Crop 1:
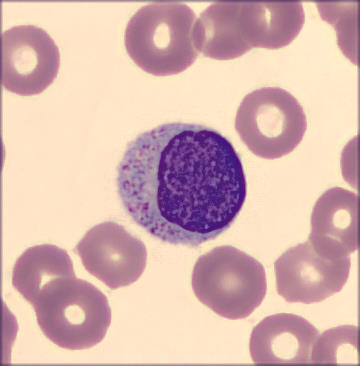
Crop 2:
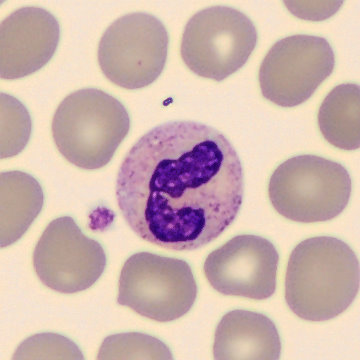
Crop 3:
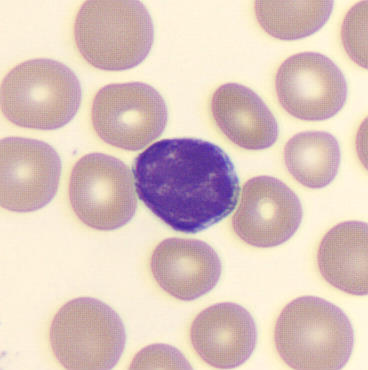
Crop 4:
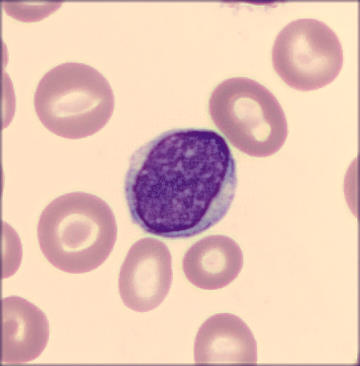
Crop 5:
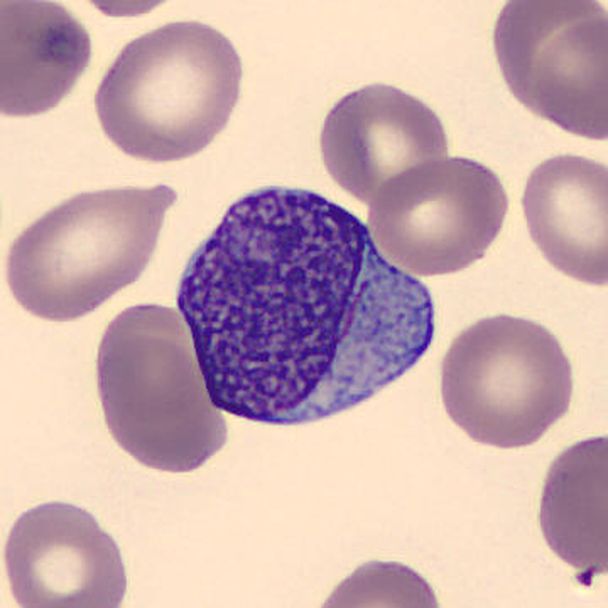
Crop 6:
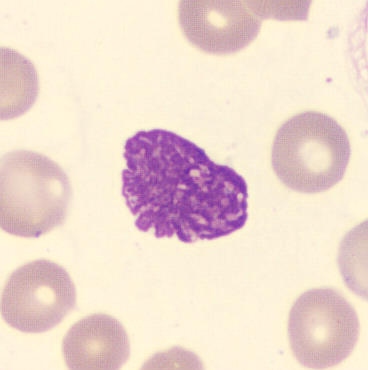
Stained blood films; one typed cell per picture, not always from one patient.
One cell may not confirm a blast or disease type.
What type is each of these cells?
Crop 1: large granular lymphocyte
Crop 2: neutrophil
Crop 3: chronic lymphocytic leukemia cell
Crop 4: chronic lymphocytic leukemia cell
Crop 5: myeloblast
Crop 6: lysed cell